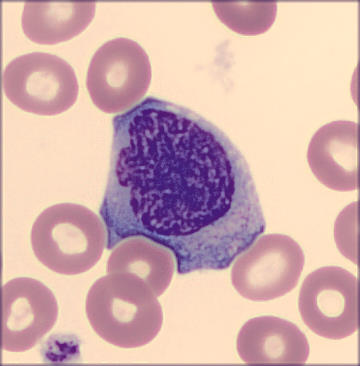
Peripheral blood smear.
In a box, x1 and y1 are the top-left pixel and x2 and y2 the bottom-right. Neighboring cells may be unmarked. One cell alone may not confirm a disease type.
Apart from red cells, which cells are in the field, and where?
Hyperbasophilic/activated lymphocyte: x1=95 y1=95 x2=264 y2=275